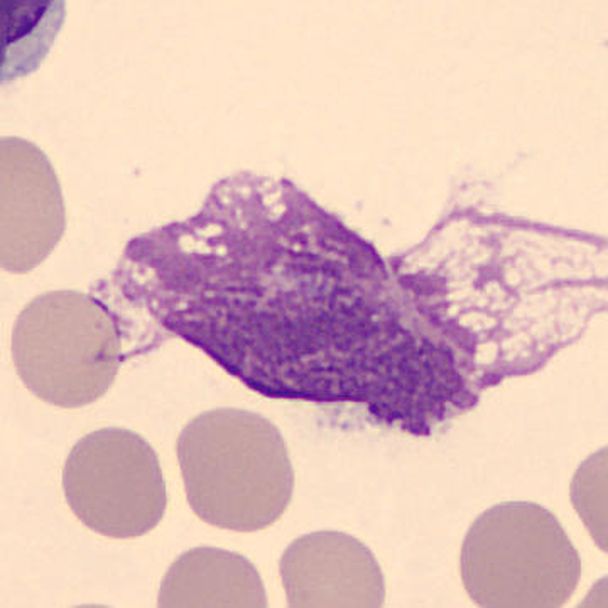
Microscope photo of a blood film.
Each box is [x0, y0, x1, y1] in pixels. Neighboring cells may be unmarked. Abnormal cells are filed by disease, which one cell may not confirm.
[107, 169, 595, 464]: lysed cell